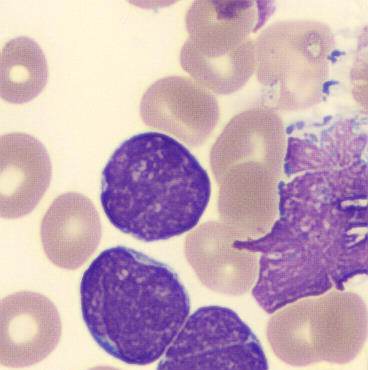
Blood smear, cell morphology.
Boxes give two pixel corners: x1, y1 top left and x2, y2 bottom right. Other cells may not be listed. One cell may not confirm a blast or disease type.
Mantle cell lymphoma cell: x1=77 y1=245 x2=189 y2=366
Mantle cell lymphoma cell: x1=97 y1=129 x2=212 y2=243
Lysed cell: x1=248 y1=89 x2=368 y2=349
3 cells are marked: mantle cell lymphoma cell (2) and lysed cell (1).